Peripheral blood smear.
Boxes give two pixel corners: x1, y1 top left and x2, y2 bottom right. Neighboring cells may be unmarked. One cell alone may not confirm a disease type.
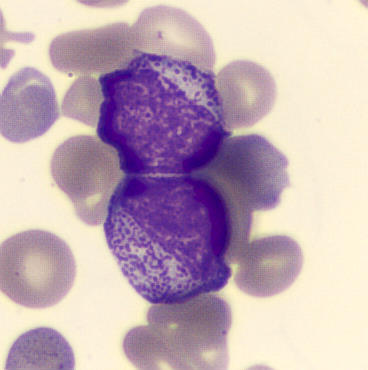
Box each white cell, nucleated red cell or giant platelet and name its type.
Myelocyte: x1=95 y1=49 x2=227 y2=179
Myelocyte: x1=102 y1=167 x2=237 y2=303